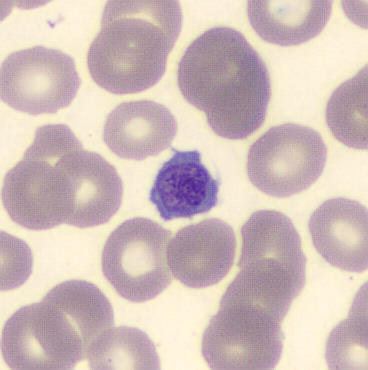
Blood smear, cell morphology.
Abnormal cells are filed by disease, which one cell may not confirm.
Cell type: giant platelet.